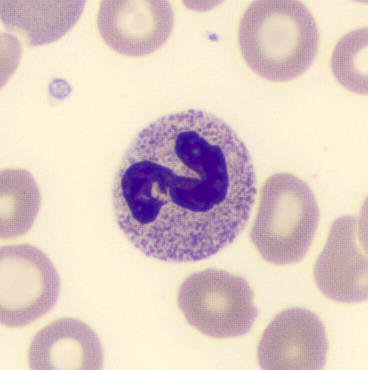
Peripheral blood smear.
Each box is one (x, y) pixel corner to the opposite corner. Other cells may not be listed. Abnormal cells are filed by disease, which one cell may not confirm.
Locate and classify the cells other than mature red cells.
Neutrophil: (112, 107) to (259, 266)